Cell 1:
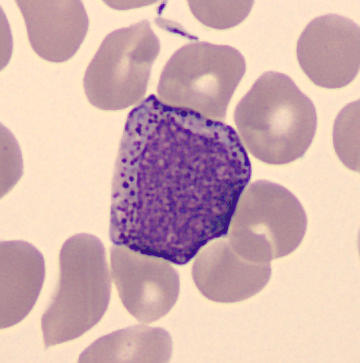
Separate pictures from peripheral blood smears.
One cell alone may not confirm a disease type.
Promyelocyte.
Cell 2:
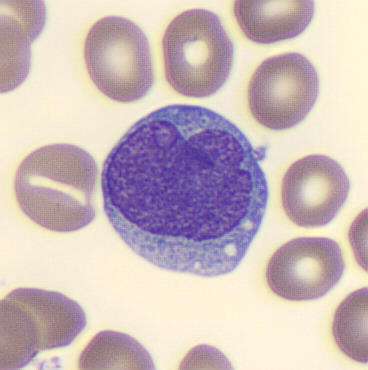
Monoblast.